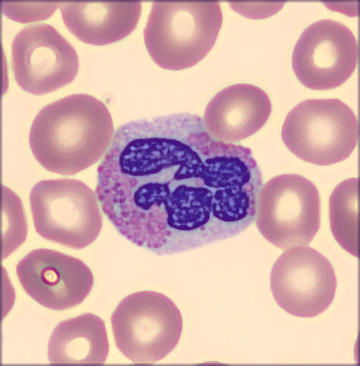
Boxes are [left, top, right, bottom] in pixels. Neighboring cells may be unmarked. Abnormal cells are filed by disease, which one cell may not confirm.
Stained blood film.
Eosinophil: [93, 110, 260, 258]